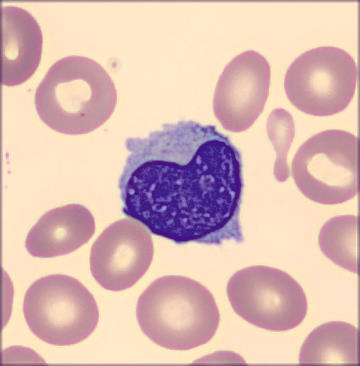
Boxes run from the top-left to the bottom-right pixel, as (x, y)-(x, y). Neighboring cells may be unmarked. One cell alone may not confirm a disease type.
Blood smear, cell morphology.
(118, 117)-(246, 248): lymphocyte